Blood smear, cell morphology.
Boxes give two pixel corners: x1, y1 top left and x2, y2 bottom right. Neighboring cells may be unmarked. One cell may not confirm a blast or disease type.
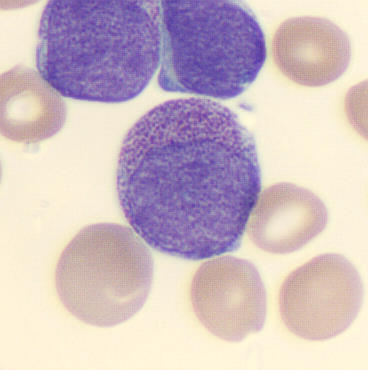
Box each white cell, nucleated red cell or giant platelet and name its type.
3 cells are marked: myeloblast (2) and lysed cell (1).
Myeloblast: x1=35 y1=0 x2=151 y2=109
Myeloblast: x1=112 y1=93 x2=267 y2=262
Lysed cell: x1=161 y1=5 x2=275 y2=99